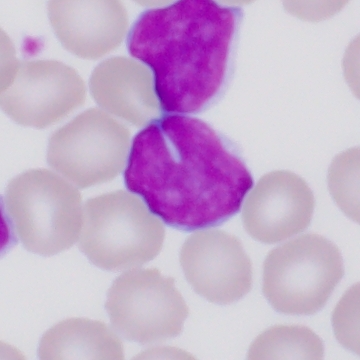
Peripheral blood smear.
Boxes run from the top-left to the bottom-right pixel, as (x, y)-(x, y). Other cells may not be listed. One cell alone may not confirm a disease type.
(123, 112)-(254, 233): follicular lymphoma cell
(127, 0)-(246, 116): follicular lymphoma cell